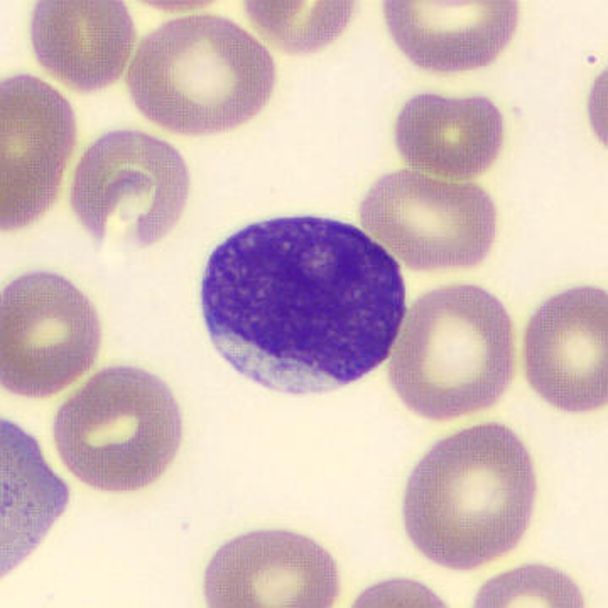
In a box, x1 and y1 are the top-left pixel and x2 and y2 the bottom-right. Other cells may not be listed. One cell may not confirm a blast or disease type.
Stained blood film.
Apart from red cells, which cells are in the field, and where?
Undifferentiated blast: x1=192 y1=204 x2=409 y2=401